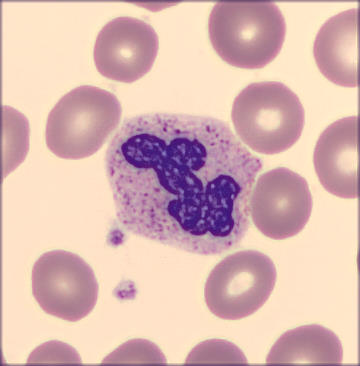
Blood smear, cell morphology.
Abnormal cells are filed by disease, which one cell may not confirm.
The cell is a neutrophil.